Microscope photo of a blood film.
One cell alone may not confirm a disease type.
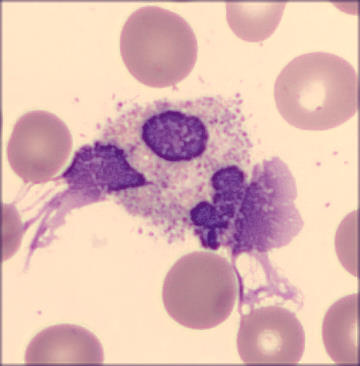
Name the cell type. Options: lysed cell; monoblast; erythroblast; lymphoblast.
The cell is a lysed cell.